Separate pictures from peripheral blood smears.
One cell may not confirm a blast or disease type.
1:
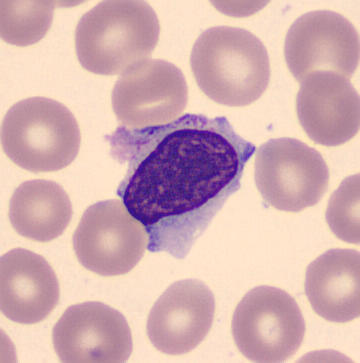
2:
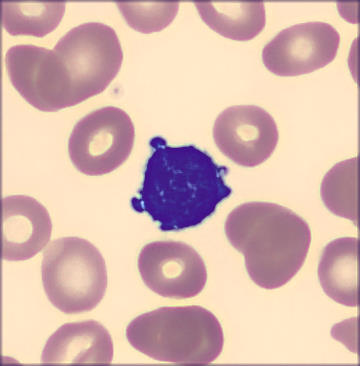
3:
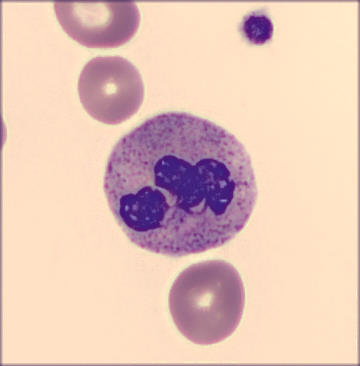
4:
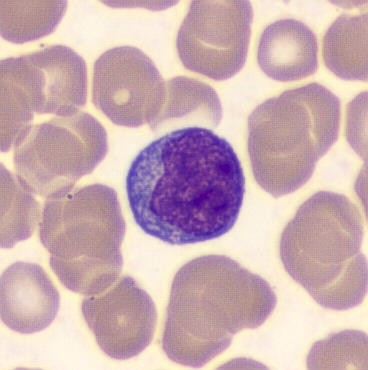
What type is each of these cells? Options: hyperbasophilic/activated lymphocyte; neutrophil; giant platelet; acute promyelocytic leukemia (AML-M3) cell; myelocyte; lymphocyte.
1: hyperbasophilic/activated lymphocyte
2: lymphocyte
3: neutrophil
4: hyperbasophilic/activated lymphocyte